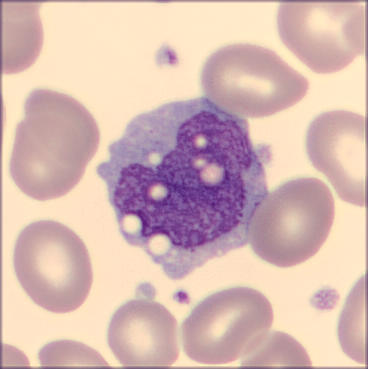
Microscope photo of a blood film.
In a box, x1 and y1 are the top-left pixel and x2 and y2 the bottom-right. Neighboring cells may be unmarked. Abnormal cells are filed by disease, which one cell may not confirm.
Monocyte: x1=98 y1=97 x2=267 y2=278